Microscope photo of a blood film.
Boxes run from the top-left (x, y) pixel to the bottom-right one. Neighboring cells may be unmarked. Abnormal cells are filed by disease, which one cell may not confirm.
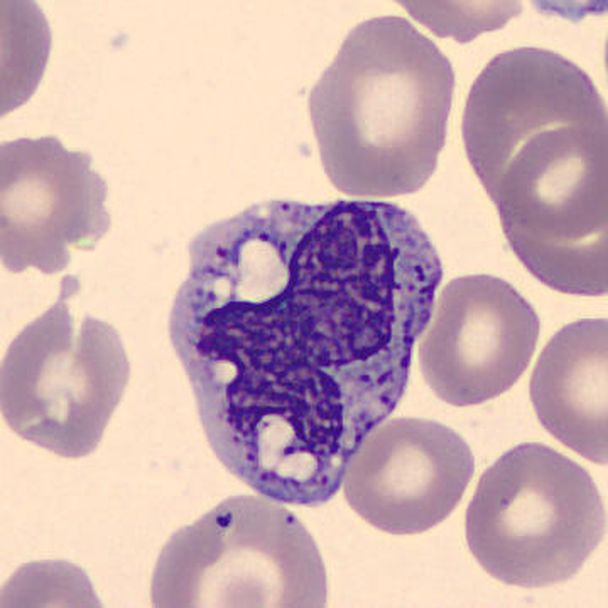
Monocyte: (169, 193) to (445, 511)